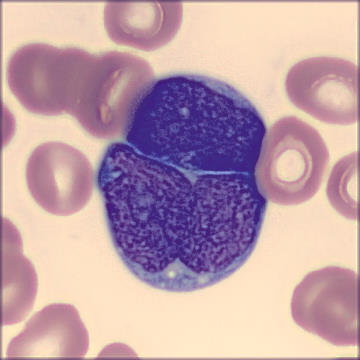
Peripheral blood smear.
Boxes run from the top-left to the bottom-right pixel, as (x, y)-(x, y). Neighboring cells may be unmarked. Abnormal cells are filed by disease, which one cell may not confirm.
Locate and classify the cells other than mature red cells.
Undifferentiated blast: (96, 156)-(273, 360)
Undifferentiated blast: (111, 51)-(253, 172)